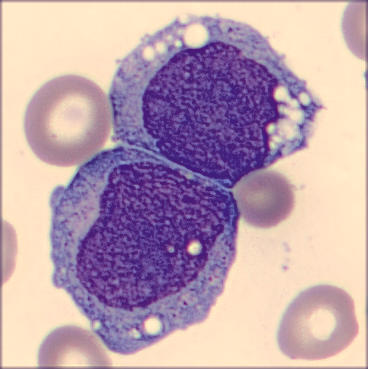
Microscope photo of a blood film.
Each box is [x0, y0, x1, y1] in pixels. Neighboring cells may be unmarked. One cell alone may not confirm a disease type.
Monoblast: [44, 143, 235, 353]
Monoblast: [111, 15, 317, 184]